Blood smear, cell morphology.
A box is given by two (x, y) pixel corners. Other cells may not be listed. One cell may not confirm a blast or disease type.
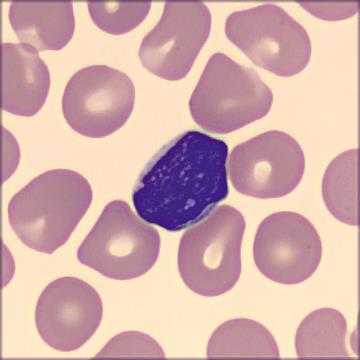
Chronic lymphocytic leukemia cell: (131, 128)-(230, 232)